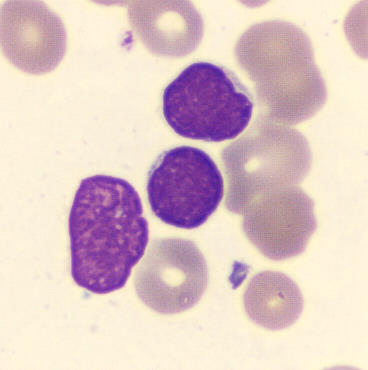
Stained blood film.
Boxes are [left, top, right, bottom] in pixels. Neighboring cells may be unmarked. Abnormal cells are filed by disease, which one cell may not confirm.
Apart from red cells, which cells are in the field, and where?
3 cells are marked: follicular lymphoma cell (3).
Follicular lymphoma cell: [63, 173, 149, 295]
Follicular lymphoma cell: [144, 144, 224, 229]
Follicular lymphoma cell: [158, 59, 254, 142]